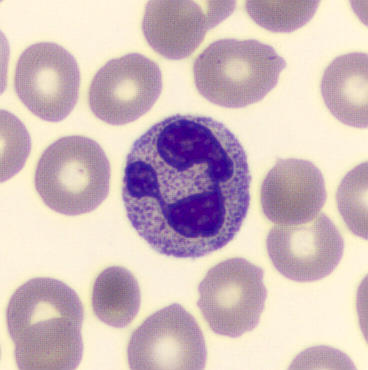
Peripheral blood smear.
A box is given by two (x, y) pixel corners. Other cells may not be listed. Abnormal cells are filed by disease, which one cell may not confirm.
Neutrophil: (119, 110)-(256, 262)